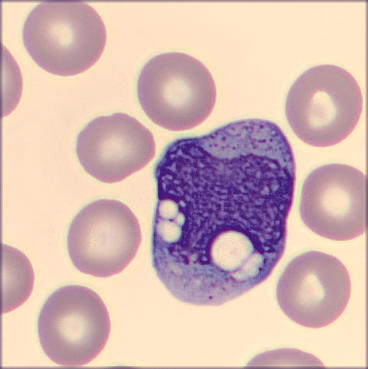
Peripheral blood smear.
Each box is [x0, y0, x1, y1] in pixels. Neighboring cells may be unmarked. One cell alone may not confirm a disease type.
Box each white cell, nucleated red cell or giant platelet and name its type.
Monocyte: [148, 118, 297, 308]